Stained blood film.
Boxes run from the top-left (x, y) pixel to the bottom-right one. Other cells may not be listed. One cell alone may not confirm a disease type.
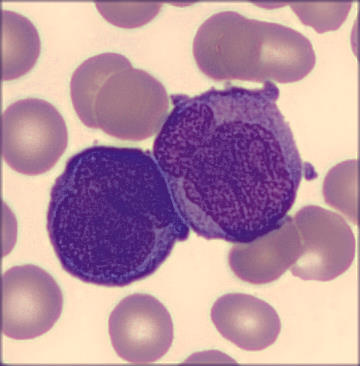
Acute promyelocytic leukemia (AML-M3) cell: (42, 143) to (188, 288)
Acute promyelocytic leukemia (AML-M3) cell: (150, 85) to (302, 244)